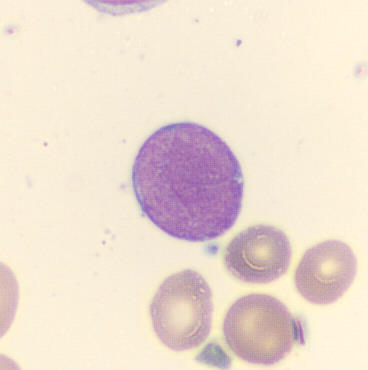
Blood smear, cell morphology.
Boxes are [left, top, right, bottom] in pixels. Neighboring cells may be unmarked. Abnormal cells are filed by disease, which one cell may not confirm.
[129, 119, 247, 242]: lymphoblast